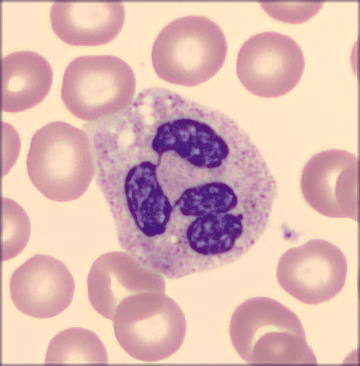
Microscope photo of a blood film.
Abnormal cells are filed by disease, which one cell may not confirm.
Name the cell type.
The cell is a neutrophil.